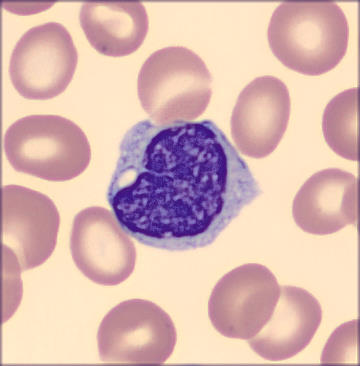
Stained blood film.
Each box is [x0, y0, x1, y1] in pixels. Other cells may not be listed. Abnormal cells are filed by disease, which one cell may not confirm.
[105, 114, 257, 254]: follicular lymphoma cell